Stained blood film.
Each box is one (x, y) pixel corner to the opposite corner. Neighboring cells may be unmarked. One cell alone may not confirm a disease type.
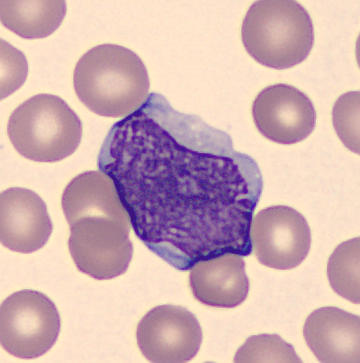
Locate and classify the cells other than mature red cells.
Lymphoblast: (95, 91) to (262, 273)